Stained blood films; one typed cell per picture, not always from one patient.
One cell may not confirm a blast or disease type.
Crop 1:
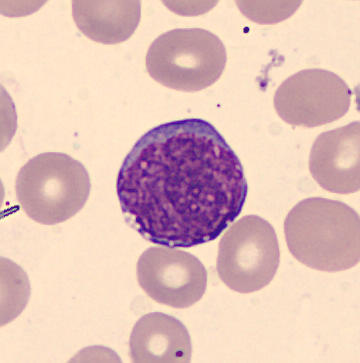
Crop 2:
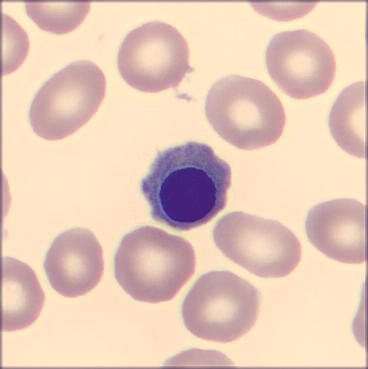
Crop 1: myeloblast
Crop 2: erythroblast